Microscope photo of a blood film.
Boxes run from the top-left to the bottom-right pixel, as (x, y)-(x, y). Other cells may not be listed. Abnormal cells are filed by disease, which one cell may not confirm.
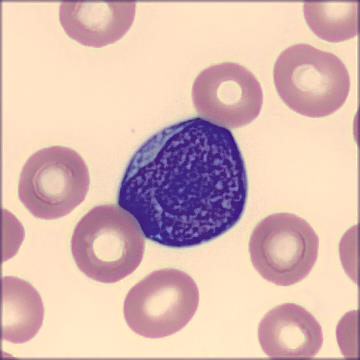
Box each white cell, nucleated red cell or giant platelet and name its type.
Undifferentiated blast: (116, 115)-(252, 251)